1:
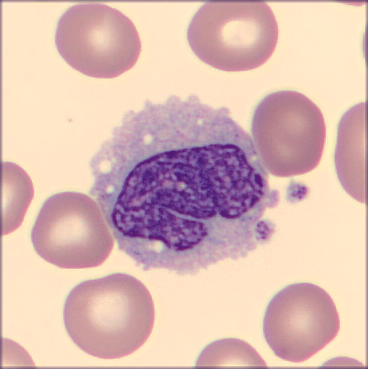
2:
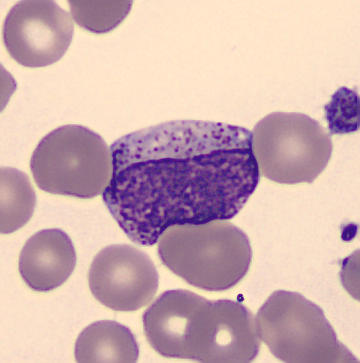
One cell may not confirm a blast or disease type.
Stained blood films; one typed cell per picture, not always from one patient.
1: monocyte
2: myelocyte